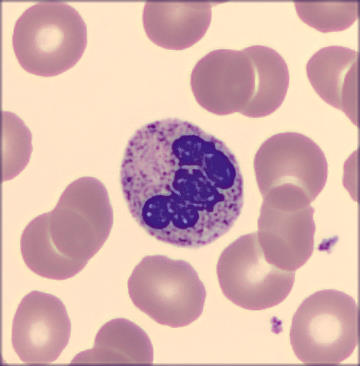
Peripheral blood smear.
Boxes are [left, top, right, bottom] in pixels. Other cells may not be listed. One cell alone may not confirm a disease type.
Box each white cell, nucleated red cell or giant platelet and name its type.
Neutrophil: [118, 115, 245, 248]